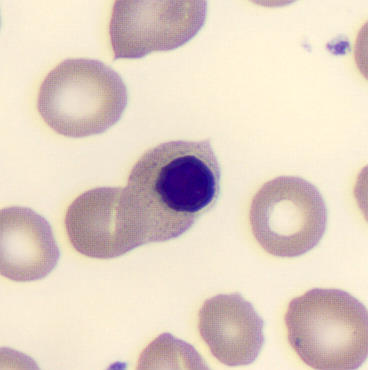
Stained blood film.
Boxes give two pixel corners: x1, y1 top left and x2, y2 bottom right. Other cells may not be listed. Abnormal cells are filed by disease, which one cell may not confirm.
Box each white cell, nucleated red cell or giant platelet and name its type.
Erythroblast: x1=119 y1=136 x2=222 y2=246